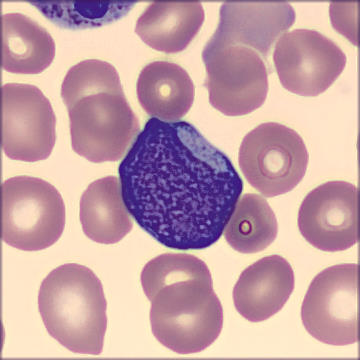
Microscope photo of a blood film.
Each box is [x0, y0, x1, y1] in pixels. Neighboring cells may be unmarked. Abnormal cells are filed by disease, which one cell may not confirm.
[117, 117, 243, 252]: lymphoblast